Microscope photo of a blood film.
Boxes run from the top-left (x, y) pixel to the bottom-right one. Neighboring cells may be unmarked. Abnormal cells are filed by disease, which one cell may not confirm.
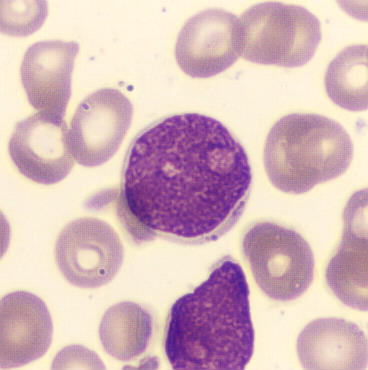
Lymphoblast: (116, 107) to (255, 249)
Lymphoblast: (161, 253) to (257, 369)